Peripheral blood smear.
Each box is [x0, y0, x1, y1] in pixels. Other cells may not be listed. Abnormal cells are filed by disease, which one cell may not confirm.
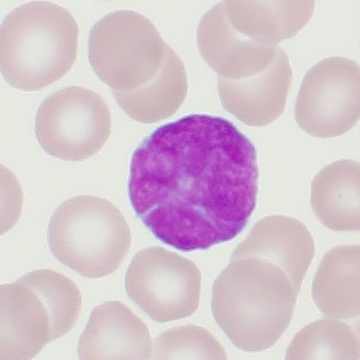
Follicular lymphoma cell: [123, 112, 261, 253]